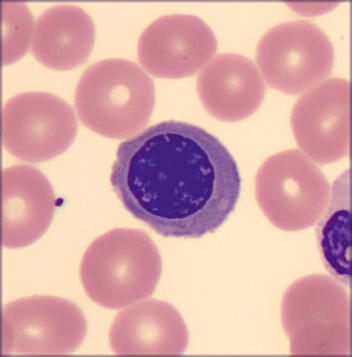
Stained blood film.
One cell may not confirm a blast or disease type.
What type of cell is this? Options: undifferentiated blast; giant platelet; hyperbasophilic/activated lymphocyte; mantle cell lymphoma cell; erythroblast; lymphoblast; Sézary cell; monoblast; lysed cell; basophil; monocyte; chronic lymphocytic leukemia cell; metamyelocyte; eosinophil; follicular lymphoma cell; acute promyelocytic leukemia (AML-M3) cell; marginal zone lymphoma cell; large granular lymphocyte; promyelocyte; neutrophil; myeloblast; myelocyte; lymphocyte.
This is an erythroblast.